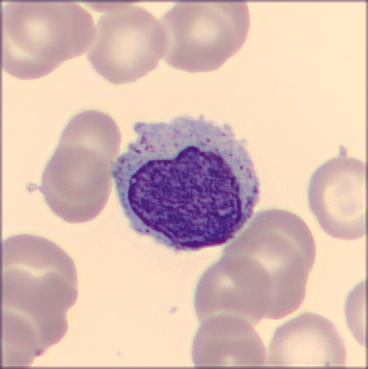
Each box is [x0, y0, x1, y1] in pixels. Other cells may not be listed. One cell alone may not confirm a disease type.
Blood smear, cell morphology.
[113, 114, 261, 254]: large granular lymphocyte